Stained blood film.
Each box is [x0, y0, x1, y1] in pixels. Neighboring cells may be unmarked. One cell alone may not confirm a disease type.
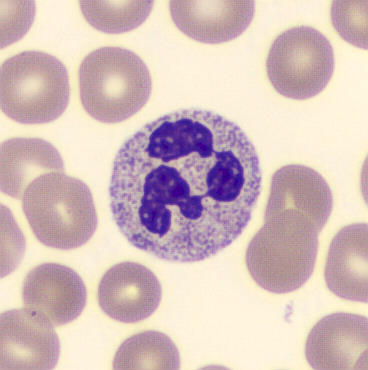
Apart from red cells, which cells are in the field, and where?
Neutrophil: [107, 106, 264, 265]